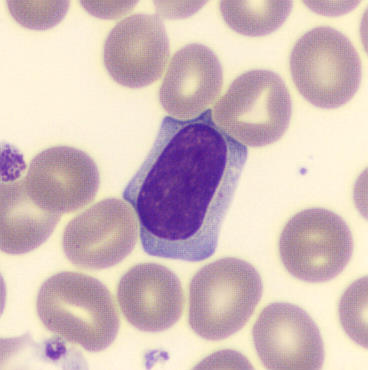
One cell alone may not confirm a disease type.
Stained blood film.
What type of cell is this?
Hyperbasophilic/activated lymphocyte.